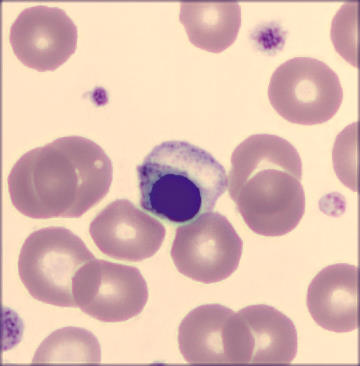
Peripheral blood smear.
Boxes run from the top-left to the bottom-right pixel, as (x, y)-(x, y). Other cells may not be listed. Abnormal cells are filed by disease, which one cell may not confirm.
(134, 139)-(227, 221): erythroblast